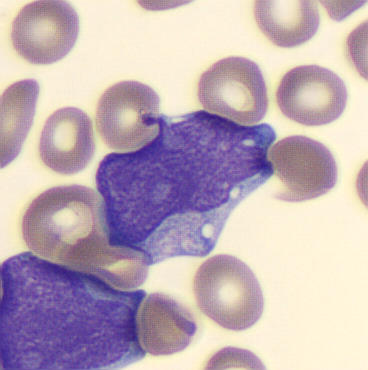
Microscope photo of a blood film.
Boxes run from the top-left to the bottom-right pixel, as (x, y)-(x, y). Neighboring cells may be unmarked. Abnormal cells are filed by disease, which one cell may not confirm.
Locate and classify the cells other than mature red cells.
Myeloblast: (6, 233)-(154, 370)
Myeloblast: (93, 107)-(280, 266)